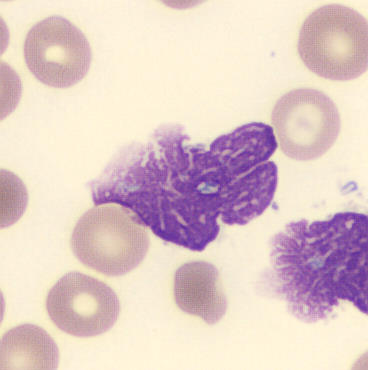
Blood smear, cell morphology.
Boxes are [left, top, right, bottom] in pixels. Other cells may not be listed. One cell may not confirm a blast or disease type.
[87, 120, 280, 254]: lysed cell
[267, 190, 368, 327]: lysed cell